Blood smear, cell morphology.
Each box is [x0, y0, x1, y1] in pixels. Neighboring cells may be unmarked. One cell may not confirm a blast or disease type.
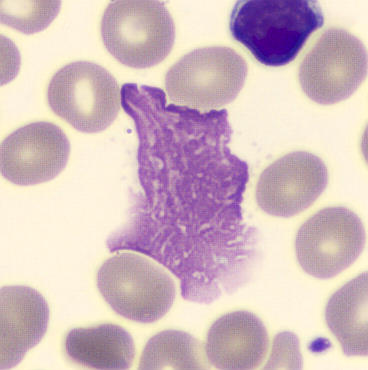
Lysed cell: [101, 81, 260, 304]